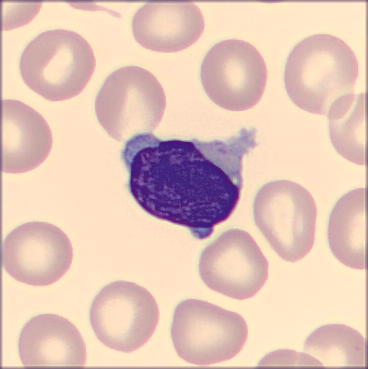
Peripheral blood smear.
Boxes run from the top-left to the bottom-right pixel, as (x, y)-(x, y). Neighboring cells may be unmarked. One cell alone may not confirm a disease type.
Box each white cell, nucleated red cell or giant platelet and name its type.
Sézary cell: (121, 132)-(246, 238)